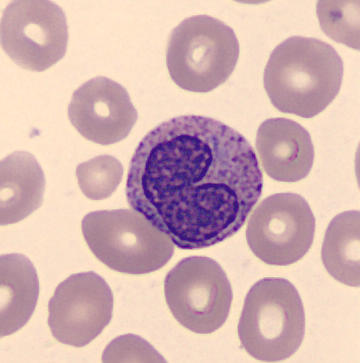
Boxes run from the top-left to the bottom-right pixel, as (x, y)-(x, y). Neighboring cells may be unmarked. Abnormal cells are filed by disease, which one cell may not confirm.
Peripheral blood smear.
(124, 113)-(262, 252): metamyelocyte